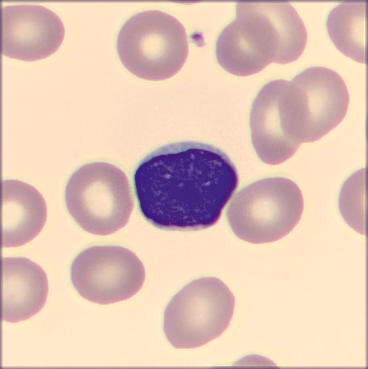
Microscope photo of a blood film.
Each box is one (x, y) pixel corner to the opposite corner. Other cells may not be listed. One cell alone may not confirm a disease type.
(131, 137) to (238, 231): chronic lymphocytic leukemia cell